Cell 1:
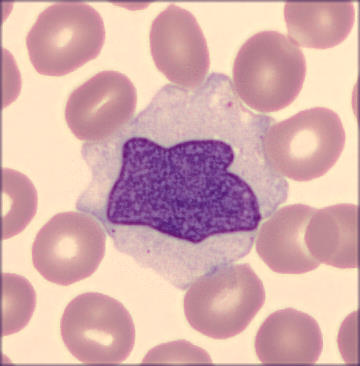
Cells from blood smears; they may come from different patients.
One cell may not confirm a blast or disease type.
Monocyte.
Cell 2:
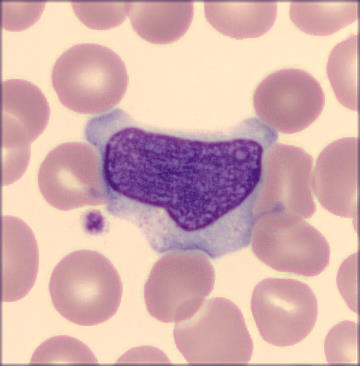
Hyperbasophilic/activated lymphocyte.
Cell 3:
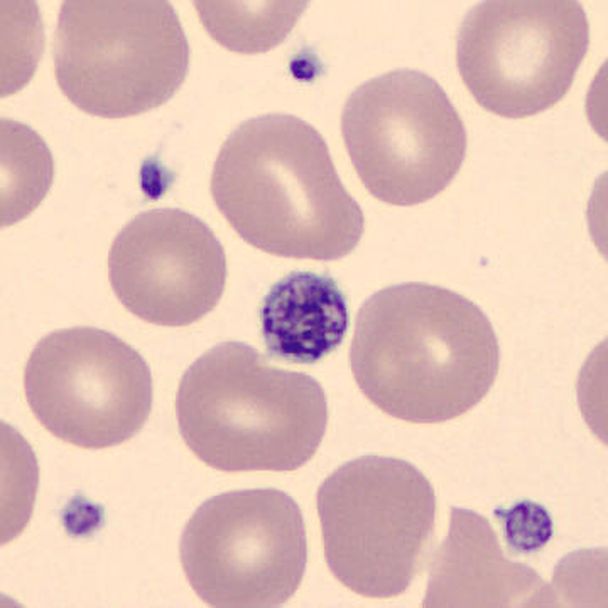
Giant platelet.
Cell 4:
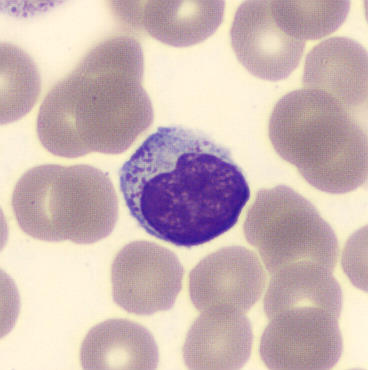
Large granular lymphocyte.
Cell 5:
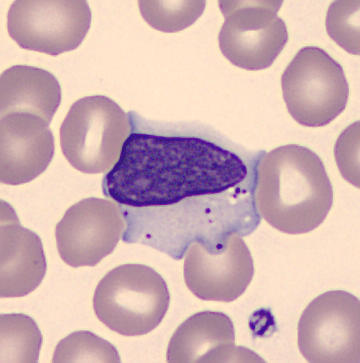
Large granular lymphocyte.
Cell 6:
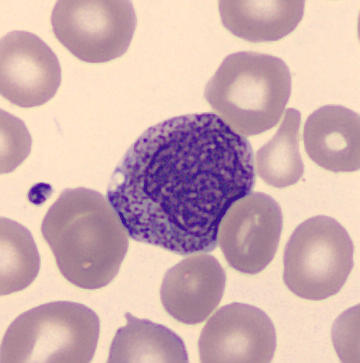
Myelocyte.